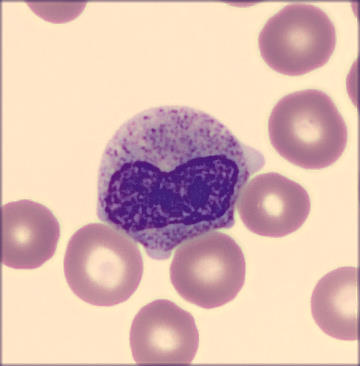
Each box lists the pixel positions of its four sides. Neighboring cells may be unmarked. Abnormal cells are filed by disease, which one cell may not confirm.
Stained blood film.
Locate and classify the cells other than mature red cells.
Metamyelocyte: left=95, top=103, right=251, bottom=260